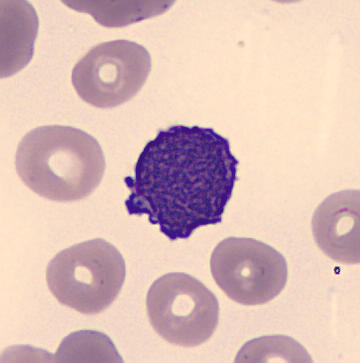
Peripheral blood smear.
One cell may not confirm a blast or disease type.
This is an acute promyelocytic leukemia (AML-M3) cell.